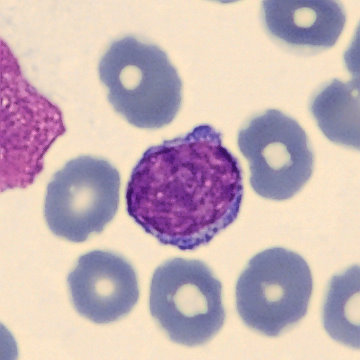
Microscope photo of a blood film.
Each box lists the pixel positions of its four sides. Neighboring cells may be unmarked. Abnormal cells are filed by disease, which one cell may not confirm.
Chronic lymphocytic leukemia cell: left=0, top=22, right=64, bottom=199
Chronic lymphocytic leukemia cell: left=124, top=122, right=245, bottom=253